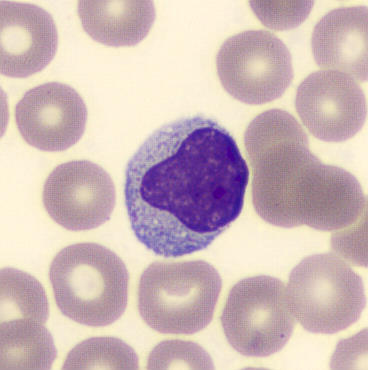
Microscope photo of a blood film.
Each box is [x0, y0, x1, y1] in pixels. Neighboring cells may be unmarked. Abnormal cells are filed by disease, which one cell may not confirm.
Lymphocyte: [112, 112, 240, 259]